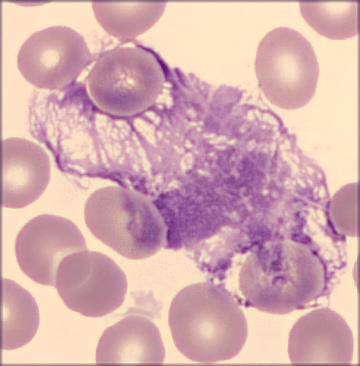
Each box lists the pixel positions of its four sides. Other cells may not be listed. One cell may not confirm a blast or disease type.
Microscope photo of a blood film.
Lysed cell: left=45, top=63, right=337, bottom=292